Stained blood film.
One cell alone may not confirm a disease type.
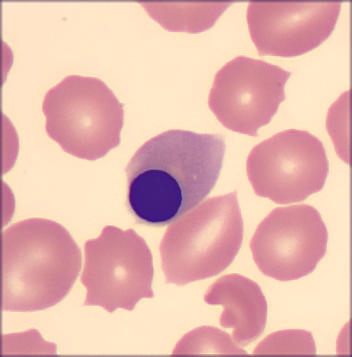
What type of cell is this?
Erythroblast.